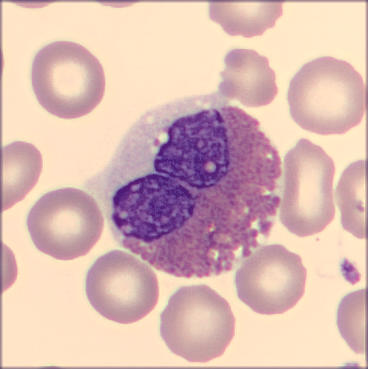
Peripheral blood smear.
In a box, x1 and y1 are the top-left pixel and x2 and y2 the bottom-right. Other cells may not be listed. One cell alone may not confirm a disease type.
x1=104 y1=91 x2=279 y2=281: eosinophil